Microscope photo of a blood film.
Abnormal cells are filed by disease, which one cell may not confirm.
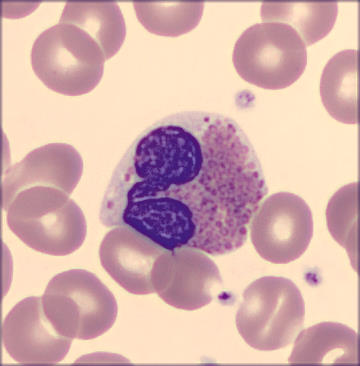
The cell is an eosinophil.